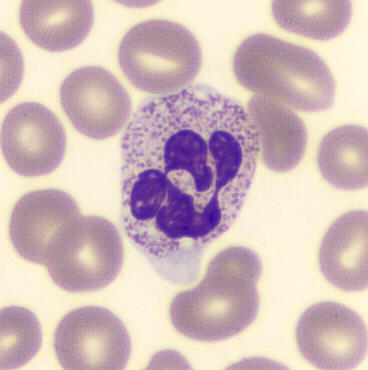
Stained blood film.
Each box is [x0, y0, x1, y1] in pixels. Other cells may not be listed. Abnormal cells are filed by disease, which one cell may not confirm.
[116, 81, 260, 286]: neutrophil